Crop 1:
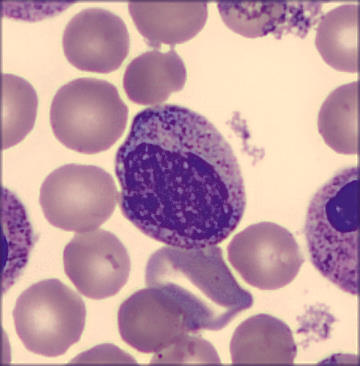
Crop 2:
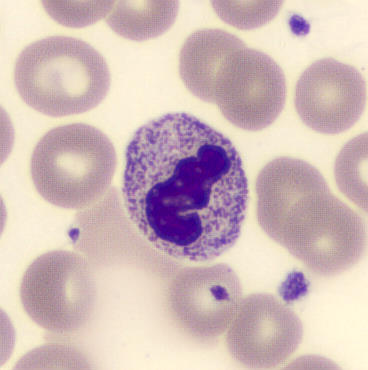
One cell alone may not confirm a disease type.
Cells from blood smears; they may come from different patients.
Crop 1: myelocyte
Crop 2: neutrophil